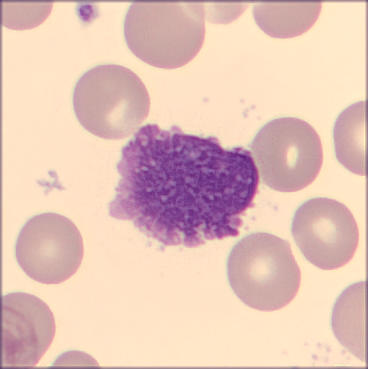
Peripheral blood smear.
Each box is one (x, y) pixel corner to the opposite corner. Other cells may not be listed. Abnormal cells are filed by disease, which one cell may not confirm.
(108, 122) to (259, 250): lysed cell